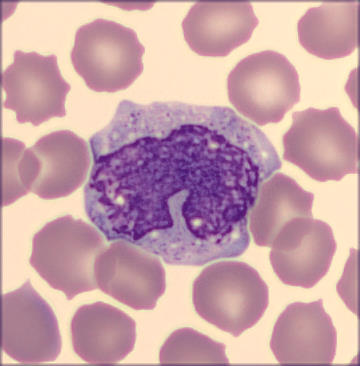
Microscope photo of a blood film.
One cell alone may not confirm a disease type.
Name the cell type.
Monocyte.